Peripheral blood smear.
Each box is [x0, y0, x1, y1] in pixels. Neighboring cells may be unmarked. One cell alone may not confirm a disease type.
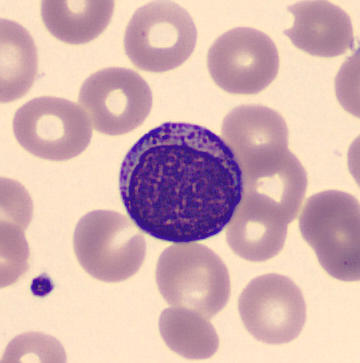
Large granular lymphocyte: [117, 120, 244, 243]